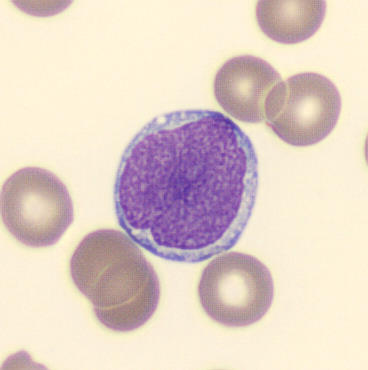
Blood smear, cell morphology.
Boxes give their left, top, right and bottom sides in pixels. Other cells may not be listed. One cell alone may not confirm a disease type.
Monoblast: left=111, top=106, right=261, bottom=265